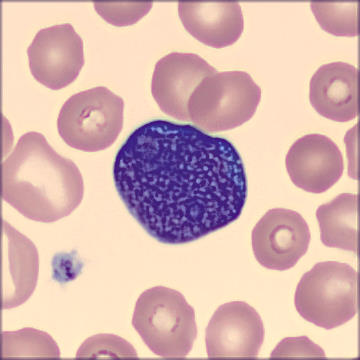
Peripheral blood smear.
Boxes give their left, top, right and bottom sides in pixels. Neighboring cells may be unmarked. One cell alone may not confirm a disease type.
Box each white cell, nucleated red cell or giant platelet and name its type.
Lymphoblast: left=111, top=117, right=250, bottom=246